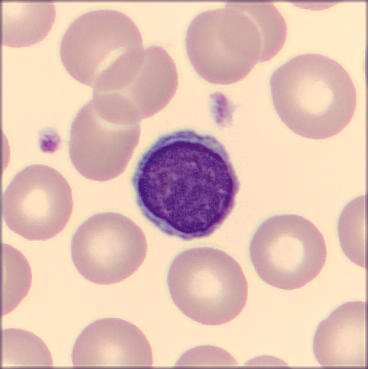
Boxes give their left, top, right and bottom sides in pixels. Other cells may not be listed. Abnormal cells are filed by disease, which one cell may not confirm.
Peripheral blood smear.
Lymphocyte: left=131, top=126, right=240, bottom=240